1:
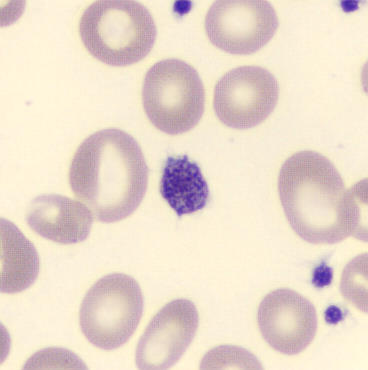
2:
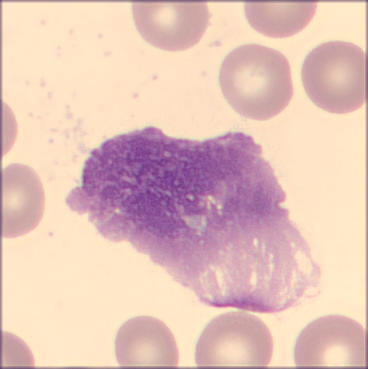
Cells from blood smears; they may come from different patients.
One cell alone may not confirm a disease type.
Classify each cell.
1: giant platelet
2: lysed cell